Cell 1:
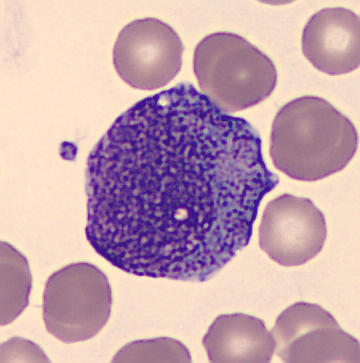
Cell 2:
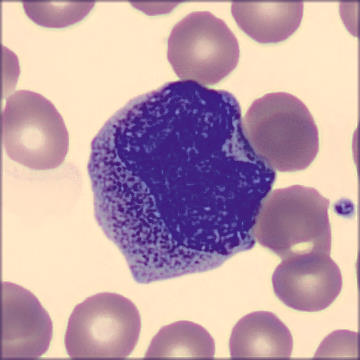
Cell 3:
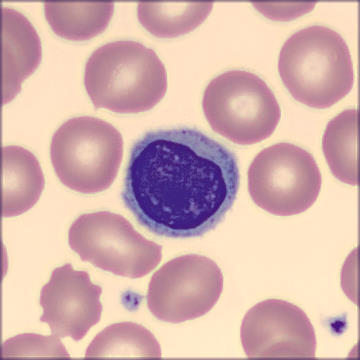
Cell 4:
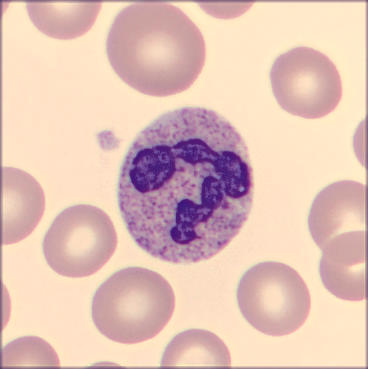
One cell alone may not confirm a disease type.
Separate pictures from peripheral blood smears.
Cell 1: promyelocyte
Cell 2: acute promyelocytic leukemia (AML-M3) cell
Cell 3: large granular lymphocyte
Cell 4: neutrophil